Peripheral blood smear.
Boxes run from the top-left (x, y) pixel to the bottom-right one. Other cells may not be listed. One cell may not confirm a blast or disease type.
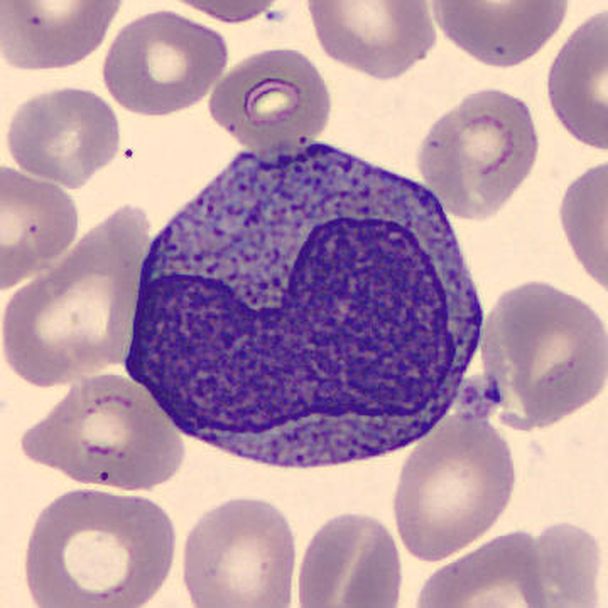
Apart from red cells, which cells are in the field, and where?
Myelocyte: (129, 137) to (482, 474)